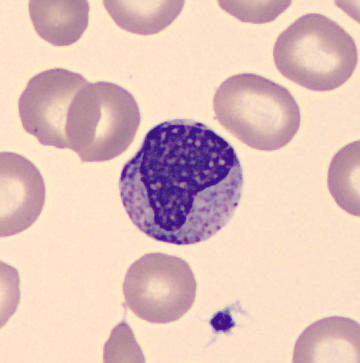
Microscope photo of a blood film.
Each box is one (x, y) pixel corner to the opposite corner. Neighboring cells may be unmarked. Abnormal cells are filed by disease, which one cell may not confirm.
(118, 117) to (245, 247): metamyelocyte